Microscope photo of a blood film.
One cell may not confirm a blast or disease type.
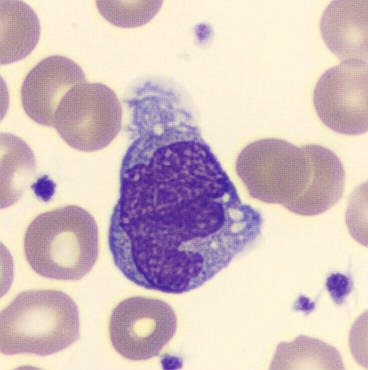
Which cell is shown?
The cell is a monocyte.